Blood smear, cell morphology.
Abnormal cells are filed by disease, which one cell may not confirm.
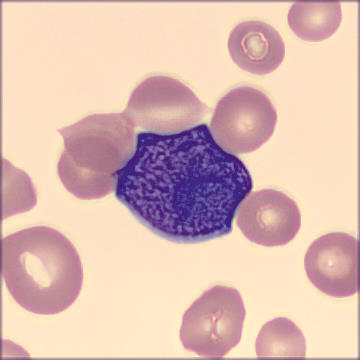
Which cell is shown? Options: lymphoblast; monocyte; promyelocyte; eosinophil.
Lymphoblast.